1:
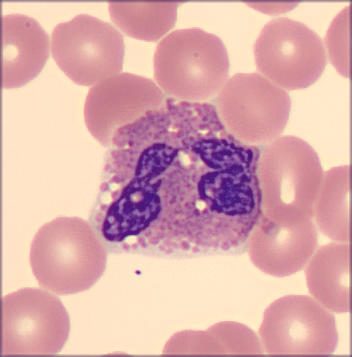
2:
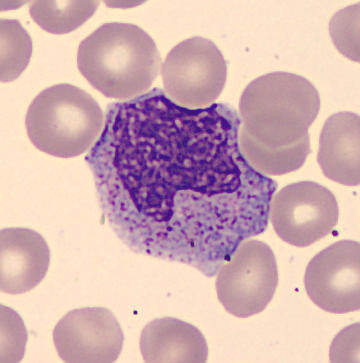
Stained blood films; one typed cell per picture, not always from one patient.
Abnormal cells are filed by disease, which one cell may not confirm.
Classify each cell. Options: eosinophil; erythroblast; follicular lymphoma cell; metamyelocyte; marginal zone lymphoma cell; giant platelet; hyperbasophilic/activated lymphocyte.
1: eosinophil
2: metamyelocyte